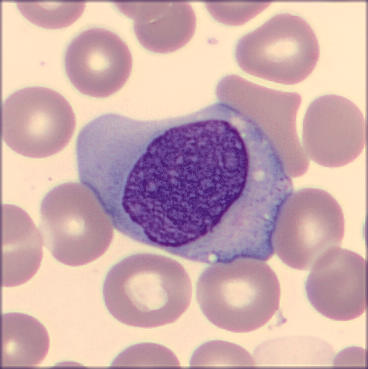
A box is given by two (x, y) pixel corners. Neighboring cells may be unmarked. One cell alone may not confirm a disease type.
Peripheral blood smear.
Hyperbasophilic/activated lymphocyte: (80, 100)-(289, 263)